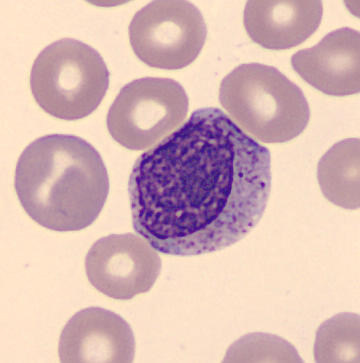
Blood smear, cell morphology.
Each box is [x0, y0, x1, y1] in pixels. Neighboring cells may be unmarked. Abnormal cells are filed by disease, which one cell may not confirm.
Myelocyte: [127, 107, 271, 259]